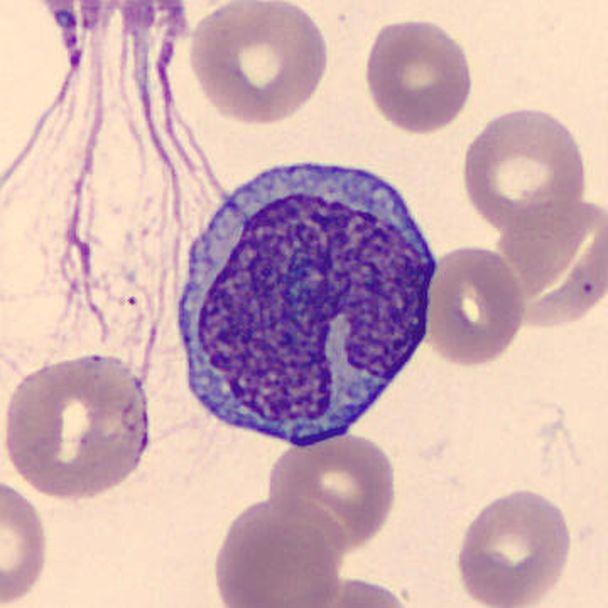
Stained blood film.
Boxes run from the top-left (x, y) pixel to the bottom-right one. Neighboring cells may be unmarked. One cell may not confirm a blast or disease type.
(171, 158) to (441, 445): monoblast